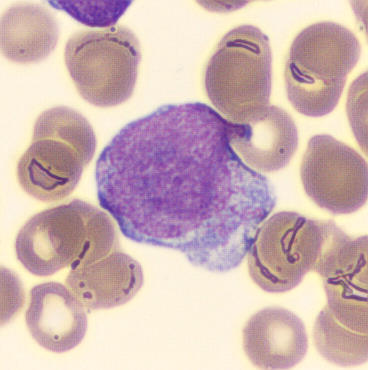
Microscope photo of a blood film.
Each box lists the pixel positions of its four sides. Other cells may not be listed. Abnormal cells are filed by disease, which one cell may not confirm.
left=91, top=98, right=278, bottom=276: acute promyelocytic leukemia (AML-M3) cell